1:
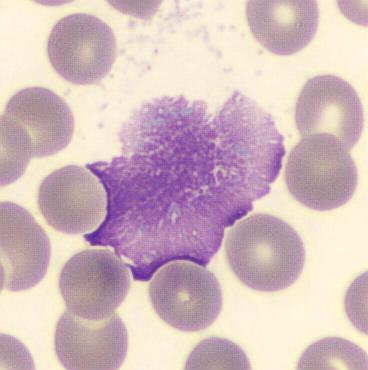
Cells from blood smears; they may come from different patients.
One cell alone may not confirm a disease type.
Lysed cell.
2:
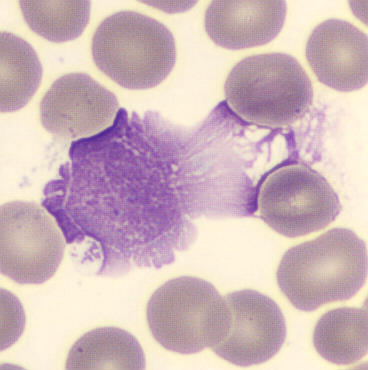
Lysed cell.
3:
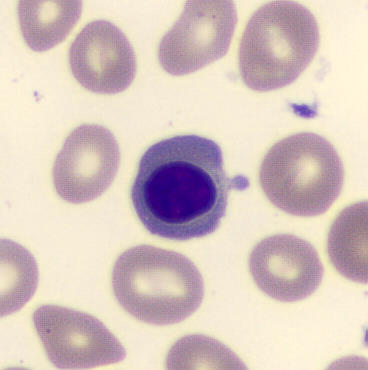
Erythroblast.